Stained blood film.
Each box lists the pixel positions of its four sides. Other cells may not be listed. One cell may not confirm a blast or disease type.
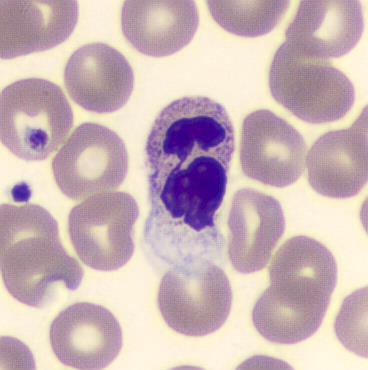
left=143, top=92, right=236, bottom=272: neutrophil